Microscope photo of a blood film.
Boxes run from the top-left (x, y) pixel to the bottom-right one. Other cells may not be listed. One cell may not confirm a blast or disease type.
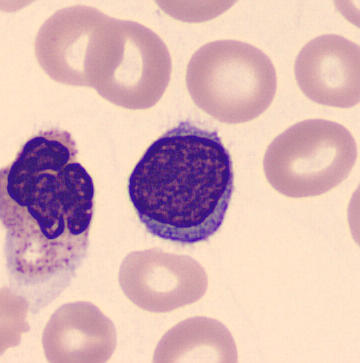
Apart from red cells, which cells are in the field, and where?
Neutrophil: (0, 121) to (96, 315)
Marginal zone lymphoma cell: (126, 119) to (236, 245)